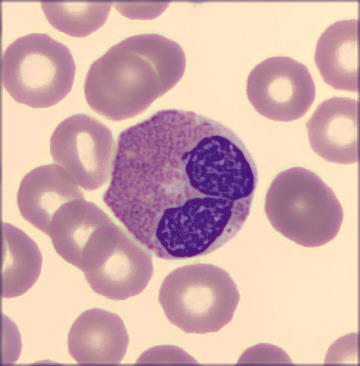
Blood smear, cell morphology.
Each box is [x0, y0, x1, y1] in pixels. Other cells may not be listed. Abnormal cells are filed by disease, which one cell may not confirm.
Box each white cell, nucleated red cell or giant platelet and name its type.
Eosinophil: [103, 108, 258, 261]